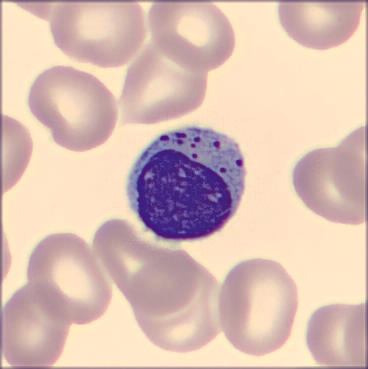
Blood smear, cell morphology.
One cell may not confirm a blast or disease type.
The cell is a large granular lymphocyte.